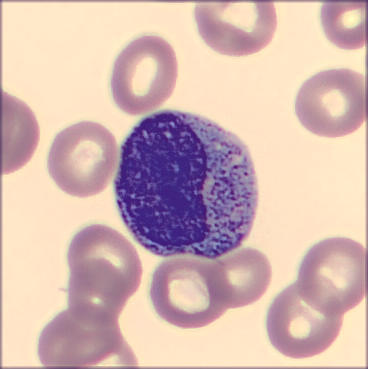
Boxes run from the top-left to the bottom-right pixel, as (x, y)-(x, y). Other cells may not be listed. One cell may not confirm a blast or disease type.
Blood smear, cell morphology.
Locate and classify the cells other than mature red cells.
Myelocyte: (110, 105)-(260, 259)